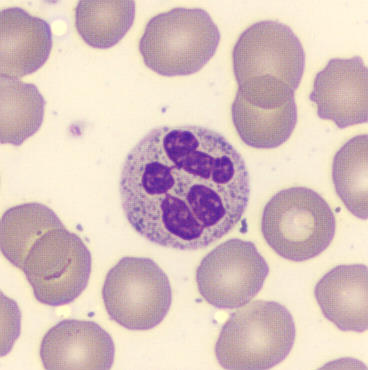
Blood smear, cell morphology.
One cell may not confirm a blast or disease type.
The cell is a neutrophil.